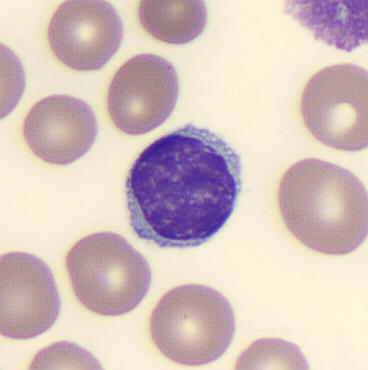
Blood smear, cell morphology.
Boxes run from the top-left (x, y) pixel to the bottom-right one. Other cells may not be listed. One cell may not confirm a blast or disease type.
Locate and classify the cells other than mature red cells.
Chronic lymphocytic leukemia cell: (124, 122) to (245, 252)
Chronic lymphocytic leukemia cell: (278, 0) to (367, 55)